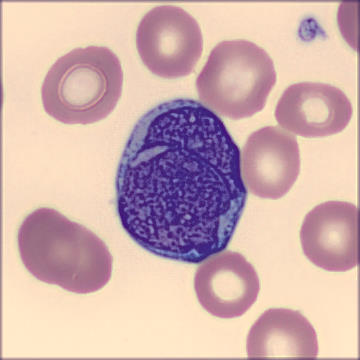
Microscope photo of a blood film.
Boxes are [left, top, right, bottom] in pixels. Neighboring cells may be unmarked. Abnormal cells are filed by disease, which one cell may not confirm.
Undifferentiated blast: [112, 98, 250, 264]